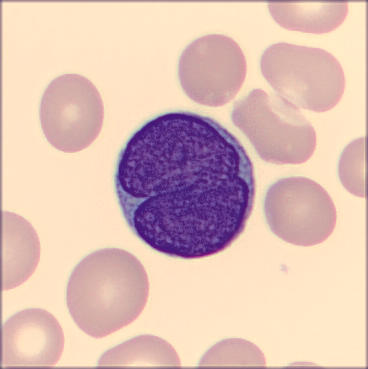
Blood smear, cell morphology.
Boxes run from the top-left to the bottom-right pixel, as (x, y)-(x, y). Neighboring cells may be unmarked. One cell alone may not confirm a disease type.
Sézary cell: (113, 108)-(256, 258)